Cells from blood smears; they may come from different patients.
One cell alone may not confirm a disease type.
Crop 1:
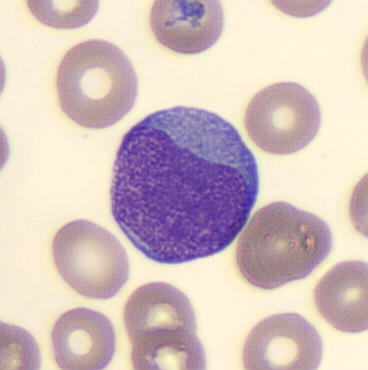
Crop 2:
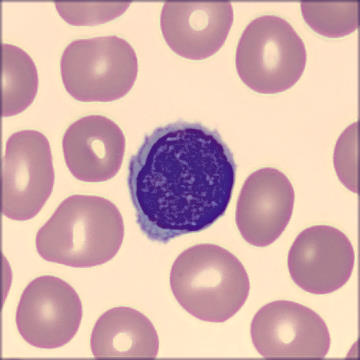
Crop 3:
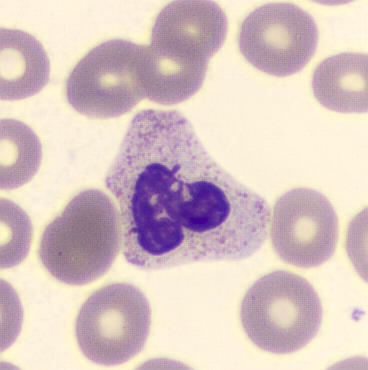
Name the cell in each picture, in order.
Crop 1: myeloblast
Crop 2: chronic lymphocytic leukemia cell
Crop 3: neutrophil